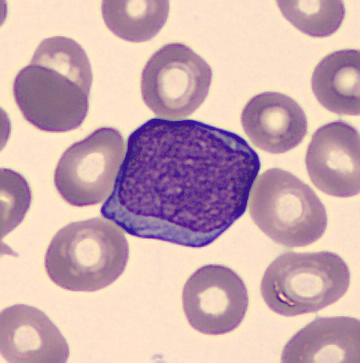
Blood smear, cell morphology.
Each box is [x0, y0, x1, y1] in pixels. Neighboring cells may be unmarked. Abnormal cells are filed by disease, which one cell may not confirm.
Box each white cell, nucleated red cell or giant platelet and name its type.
Myeloblast: [100, 116, 261, 250]